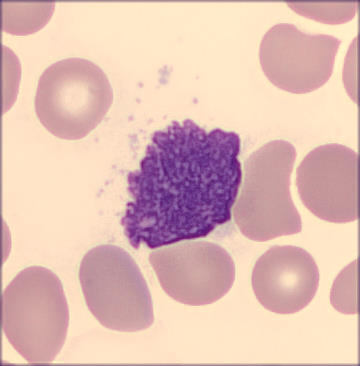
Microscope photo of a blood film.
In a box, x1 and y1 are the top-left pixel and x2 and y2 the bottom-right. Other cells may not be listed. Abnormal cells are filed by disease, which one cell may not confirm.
x1=121 y1=117 x2=243 y2=252: lysed cell